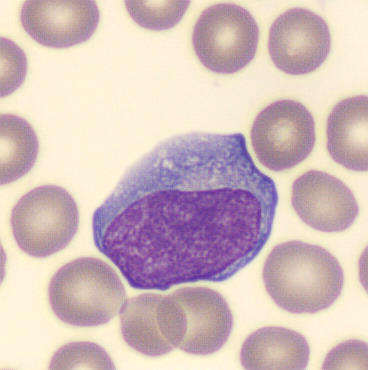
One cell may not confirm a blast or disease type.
Peripheral blood smear.
The cell is a hyperbasophilic/activated lymphocyte.